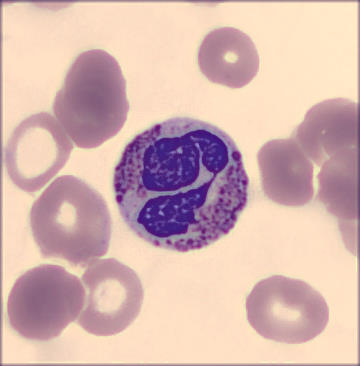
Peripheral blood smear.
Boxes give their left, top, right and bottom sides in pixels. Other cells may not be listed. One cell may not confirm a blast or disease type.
Eosinophil: left=110, top=115, right=250, bottom=255